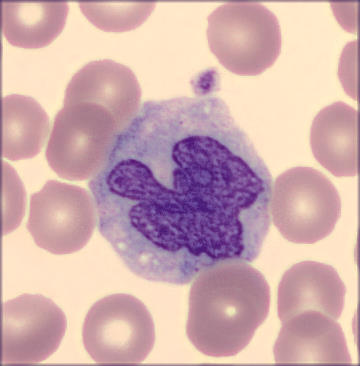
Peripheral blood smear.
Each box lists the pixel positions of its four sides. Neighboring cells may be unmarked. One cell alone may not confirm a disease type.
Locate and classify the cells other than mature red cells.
Monocyte: left=90, top=94, right=273, bottom=287